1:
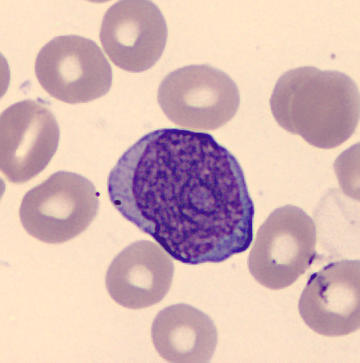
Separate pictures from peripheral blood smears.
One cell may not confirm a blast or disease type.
Lymphoblast.
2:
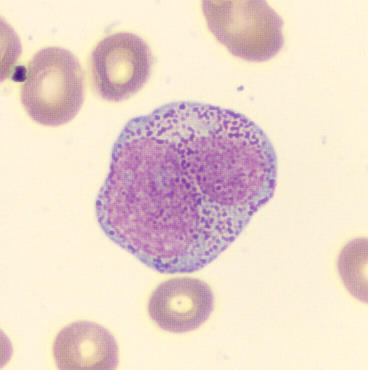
Acute promyelocytic leukemia (AML-M3) cell.
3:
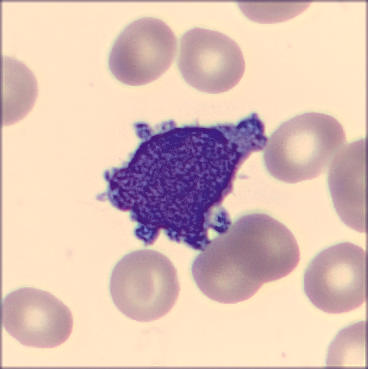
Acute promyelocytic leukemia (AML-M3) cell.
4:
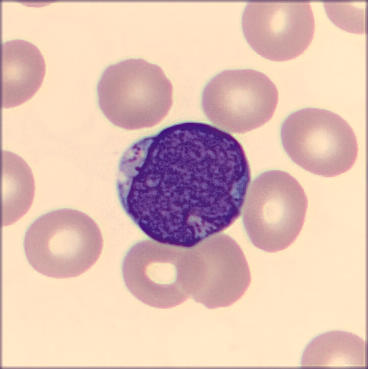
Lymphoblast.